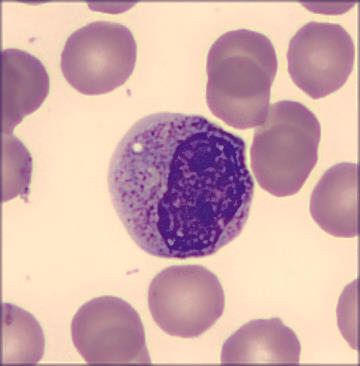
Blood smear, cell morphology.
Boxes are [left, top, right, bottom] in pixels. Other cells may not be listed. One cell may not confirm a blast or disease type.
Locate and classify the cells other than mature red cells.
Myelocyte: [106, 110, 256, 261]